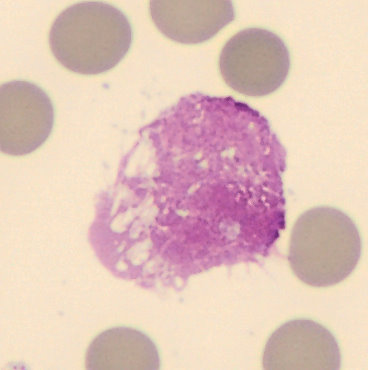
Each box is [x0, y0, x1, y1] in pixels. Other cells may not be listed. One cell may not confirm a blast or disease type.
Stained blood film.
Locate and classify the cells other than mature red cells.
Lysed cell: [90, 86, 290, 297]